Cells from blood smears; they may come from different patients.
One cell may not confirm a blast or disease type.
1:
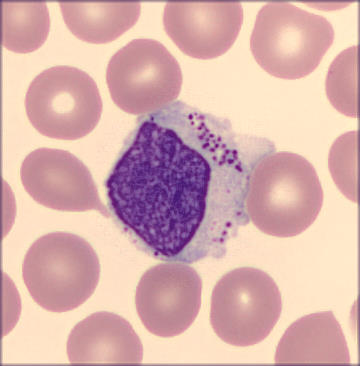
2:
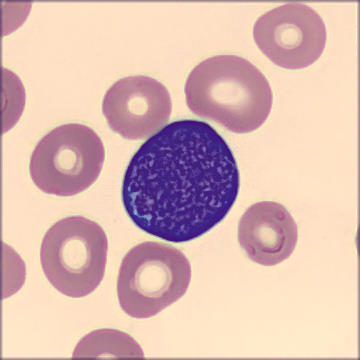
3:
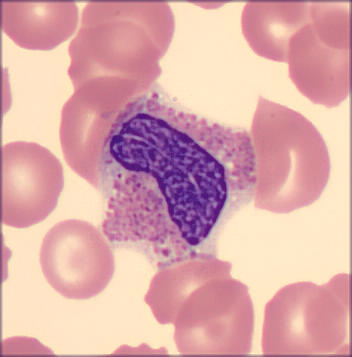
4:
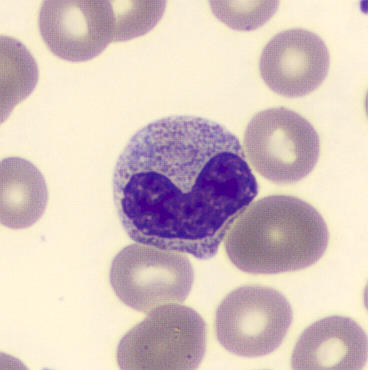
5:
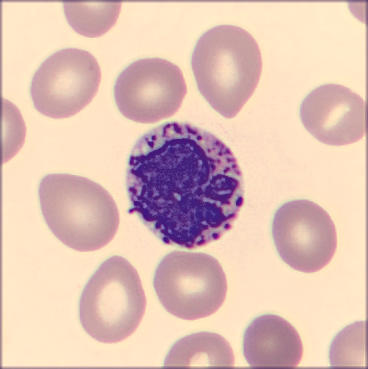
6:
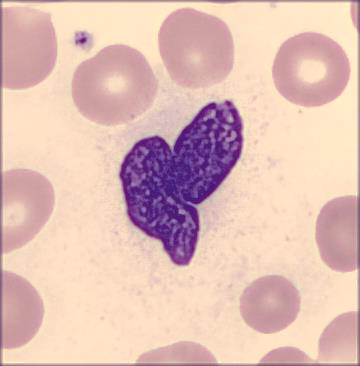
1: large granular lymphocyte
2: lymphoblast
3: eosinophil
4: metamyelocyte
5: basophil
6: lysed cell